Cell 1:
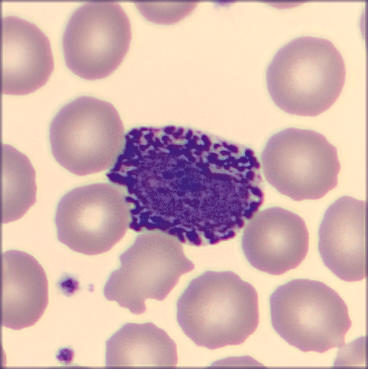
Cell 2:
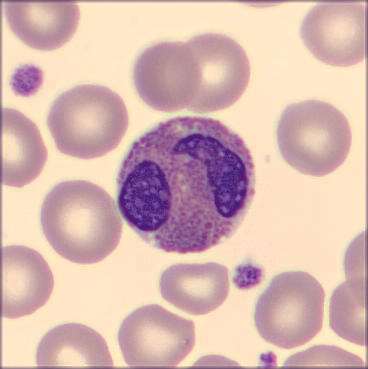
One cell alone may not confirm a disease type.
Separate pictures from peripheral blood smears.
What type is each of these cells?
Cell 1: basophil
Cell 2: eosinophil